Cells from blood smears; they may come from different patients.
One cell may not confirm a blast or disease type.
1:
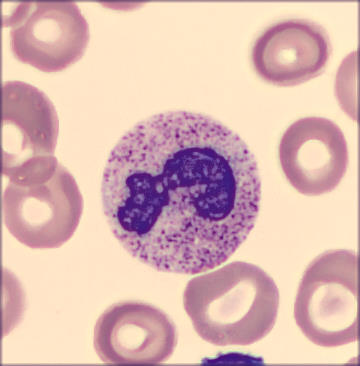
Neutrophil.
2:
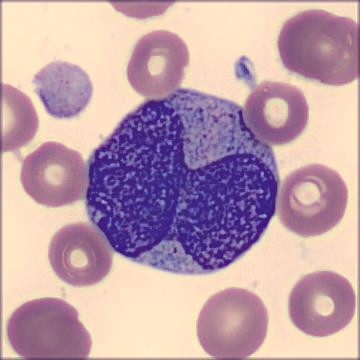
Acute promyelocytic leukemia (AML-M3) cell.
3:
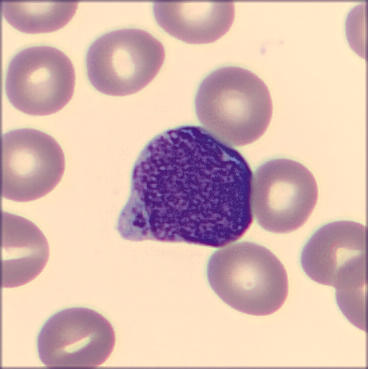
Lymphoblast.
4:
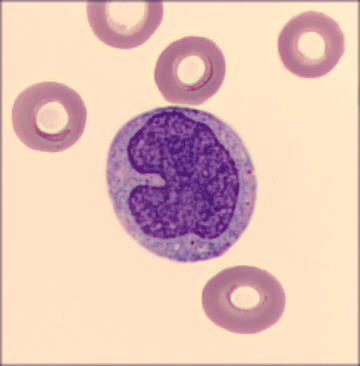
Monocyte.
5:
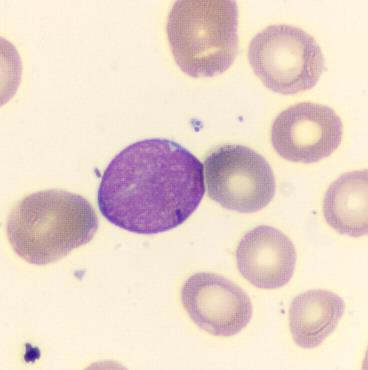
Lymphoblast.
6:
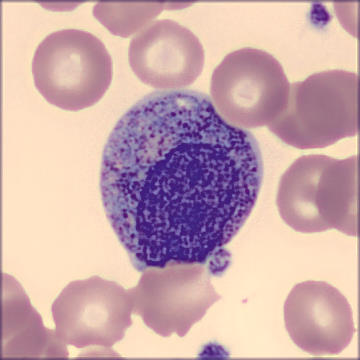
Promyelocyte.